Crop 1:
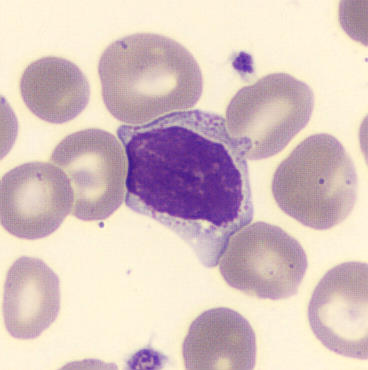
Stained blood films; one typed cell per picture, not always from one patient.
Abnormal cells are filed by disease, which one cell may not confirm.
Large granular lymphocyte.
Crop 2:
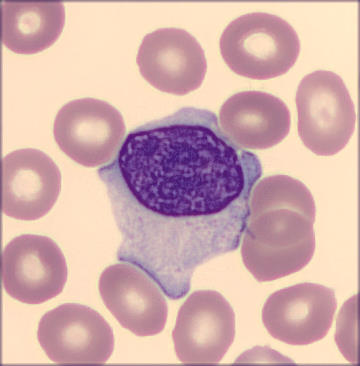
Hyperbasophilic/activated lymphocyte.
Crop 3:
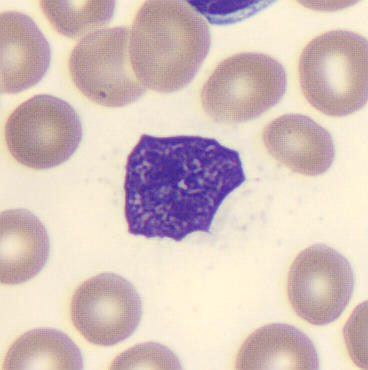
Lysed cell.